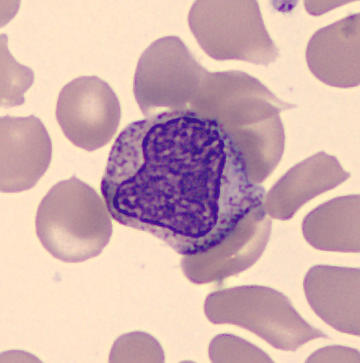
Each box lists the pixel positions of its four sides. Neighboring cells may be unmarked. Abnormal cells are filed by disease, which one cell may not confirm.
Microscope photo of a blood film.
left=100, top=106, right=268, bottom=282: myelocyte